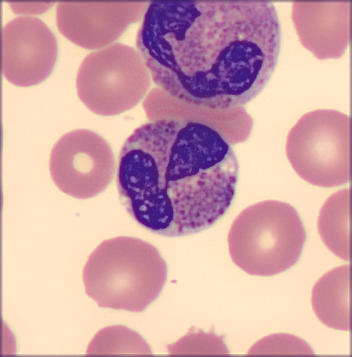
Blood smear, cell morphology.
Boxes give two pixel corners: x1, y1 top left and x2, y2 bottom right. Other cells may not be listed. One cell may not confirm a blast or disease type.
x1=117 y1=101 x2=243 y2=240: eosinophil
x1=135 y1=0 x2=283 y2=113: eosinophil